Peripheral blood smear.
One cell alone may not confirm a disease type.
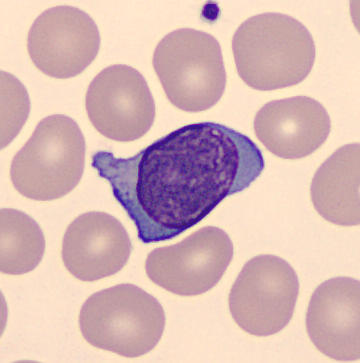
Hyperbasophilic/activated lymphocyte.